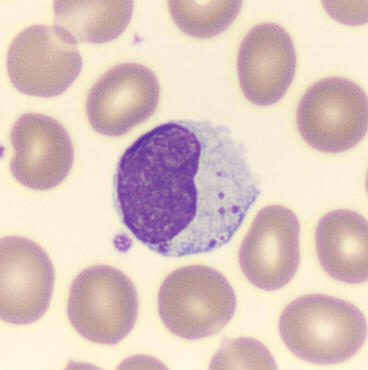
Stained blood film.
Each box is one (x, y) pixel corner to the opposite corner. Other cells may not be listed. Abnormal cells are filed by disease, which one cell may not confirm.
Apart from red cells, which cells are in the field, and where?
Large granular lymphocyte: (110, 117) to (260, 261)